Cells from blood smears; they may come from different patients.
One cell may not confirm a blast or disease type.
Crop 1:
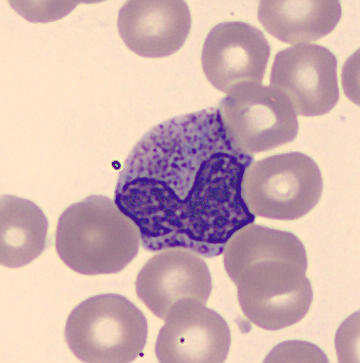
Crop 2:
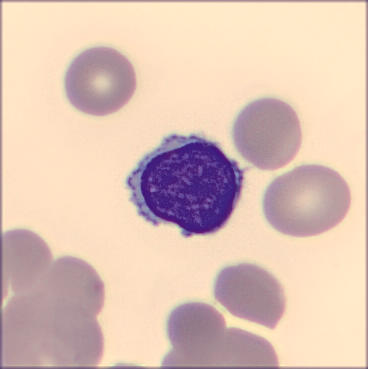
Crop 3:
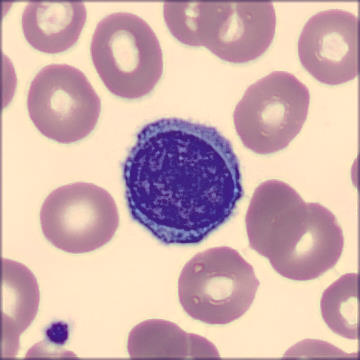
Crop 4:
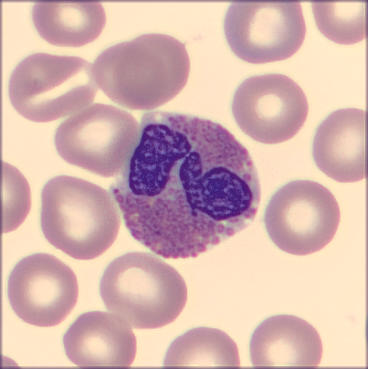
Crop 1: metamyelocyte
Crop 2: marginal zone lymphoma cell
Crop 3: mantle cell lymphoma cell
Crop 4: eosinophil